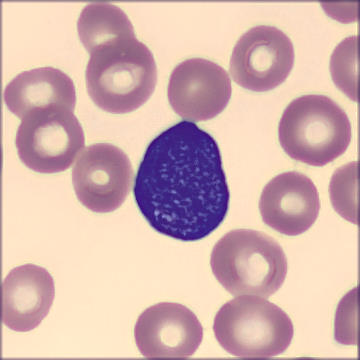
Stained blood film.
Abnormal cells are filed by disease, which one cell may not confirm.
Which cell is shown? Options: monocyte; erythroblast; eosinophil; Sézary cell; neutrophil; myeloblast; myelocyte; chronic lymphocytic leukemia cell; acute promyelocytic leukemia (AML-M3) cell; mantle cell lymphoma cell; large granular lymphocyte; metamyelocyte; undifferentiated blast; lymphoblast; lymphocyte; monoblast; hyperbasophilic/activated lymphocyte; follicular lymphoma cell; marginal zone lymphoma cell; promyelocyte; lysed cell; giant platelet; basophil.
Undifferentiated blast.